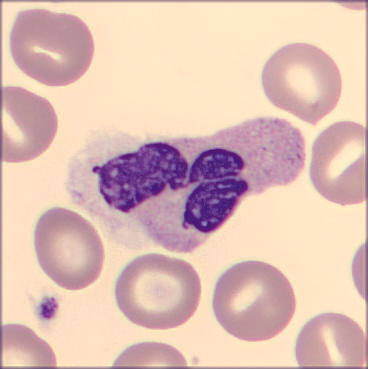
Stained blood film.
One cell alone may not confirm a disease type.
This is a neutrophil.